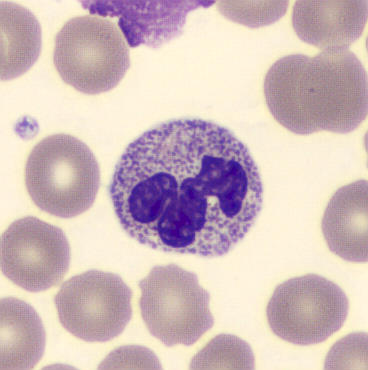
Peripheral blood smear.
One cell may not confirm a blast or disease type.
Neutrophil.